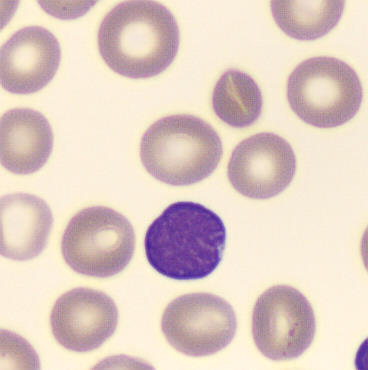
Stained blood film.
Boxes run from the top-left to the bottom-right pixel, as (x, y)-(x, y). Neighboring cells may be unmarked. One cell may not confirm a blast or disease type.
(141, 197)-(228, 281): follicular lymphoma cell